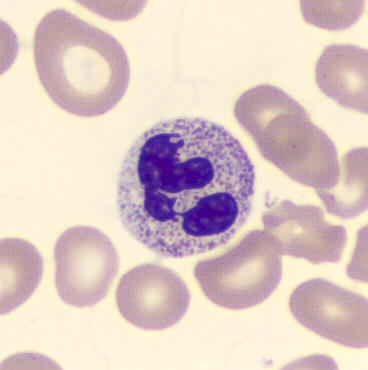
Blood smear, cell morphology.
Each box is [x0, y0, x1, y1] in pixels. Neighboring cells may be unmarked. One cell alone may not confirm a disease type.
Neutrophil: [114, 113, 258, 261]